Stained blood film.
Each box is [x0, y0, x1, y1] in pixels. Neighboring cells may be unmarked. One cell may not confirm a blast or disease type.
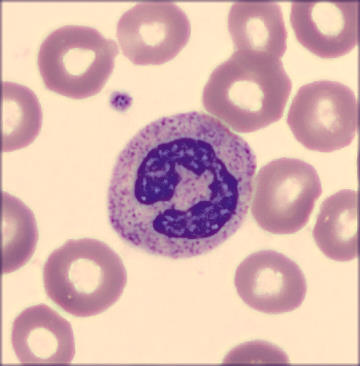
Neutrophil: [105, 110, 257, 261]